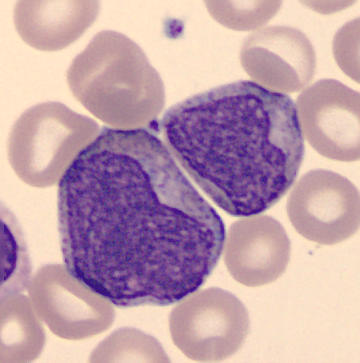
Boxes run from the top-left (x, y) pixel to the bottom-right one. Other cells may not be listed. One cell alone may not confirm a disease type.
Peripheral blood smear.
Monocyte: (55, 123) to (223, 309)
Monocyte: (159, 65) to (299, 204)